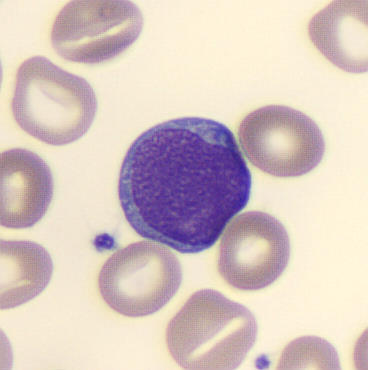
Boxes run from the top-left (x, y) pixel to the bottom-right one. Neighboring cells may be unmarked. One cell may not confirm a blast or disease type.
Peripheral blood smear.
Undifferentiated blast: (115, 110) to (254, 256)